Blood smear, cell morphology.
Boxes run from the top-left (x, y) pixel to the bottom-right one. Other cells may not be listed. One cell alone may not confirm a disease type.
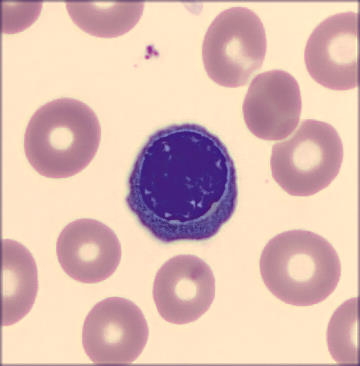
Erythroblast: (125, 120) to (239, 244)